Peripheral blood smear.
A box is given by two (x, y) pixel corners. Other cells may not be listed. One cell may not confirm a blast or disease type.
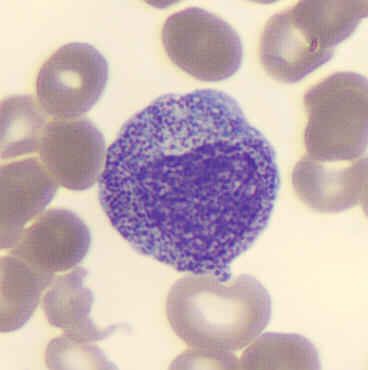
Promyelocyte: (96, 85)-(282, 279)